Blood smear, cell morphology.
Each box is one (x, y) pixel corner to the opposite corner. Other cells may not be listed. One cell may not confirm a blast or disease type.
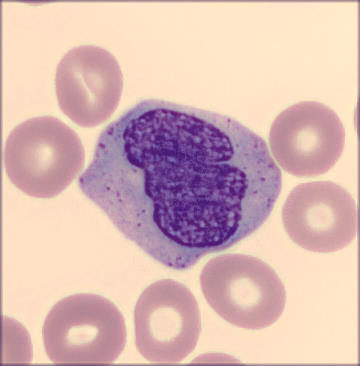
(78, 97) to (281, 271): monocyte